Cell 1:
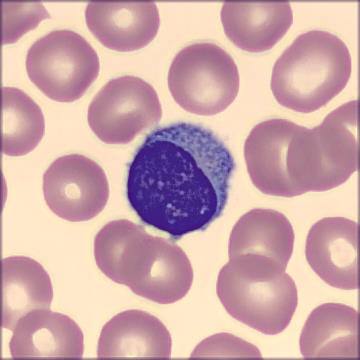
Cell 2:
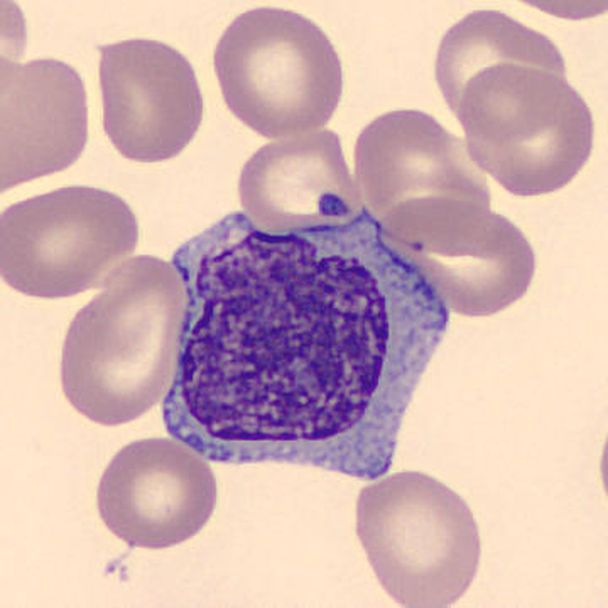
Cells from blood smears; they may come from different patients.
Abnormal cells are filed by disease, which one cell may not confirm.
Cell 1: large granular lymphocyte
Cell 2: monoblast